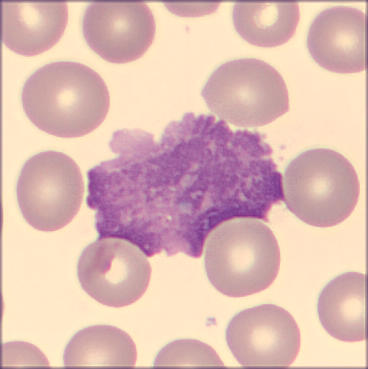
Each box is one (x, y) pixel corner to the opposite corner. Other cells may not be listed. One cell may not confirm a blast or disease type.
Stained blood film.
Lysed cell: (86, 110) to (285, 261)